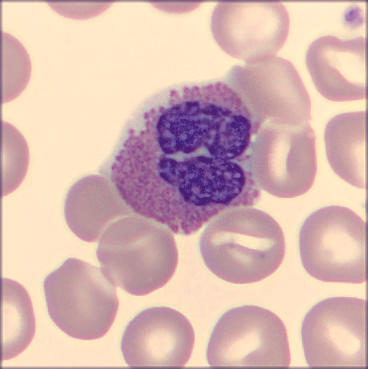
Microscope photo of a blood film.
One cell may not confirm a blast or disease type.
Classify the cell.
Eosinophil.